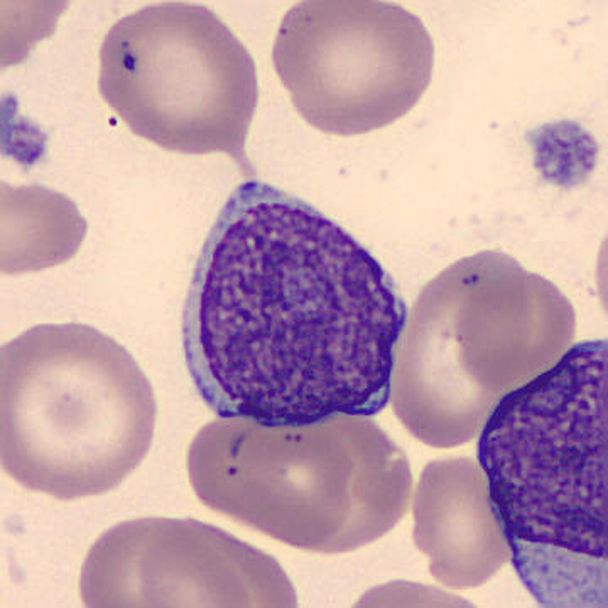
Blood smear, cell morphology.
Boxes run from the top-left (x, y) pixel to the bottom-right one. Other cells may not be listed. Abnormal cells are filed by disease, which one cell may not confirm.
Myeloblast: (178, 180) to (406, 428)